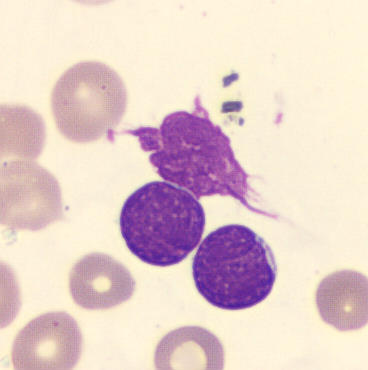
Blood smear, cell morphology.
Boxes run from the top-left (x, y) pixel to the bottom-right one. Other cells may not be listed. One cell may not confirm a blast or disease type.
Follicular lymphoma cell: (116, 179) to (205, 267)
Lysed cell: (139, 99) to (282, 198)
Follicular lymphoma cell: (190, 221) to (278, 312)
3 cells are marked: follicular lymphoma cell (2) and lysed cell (1).